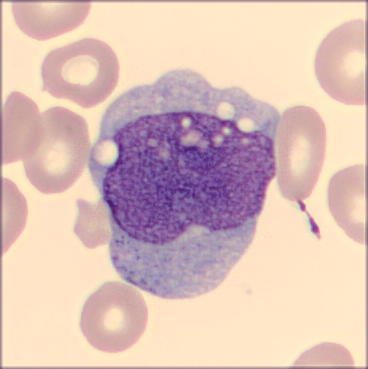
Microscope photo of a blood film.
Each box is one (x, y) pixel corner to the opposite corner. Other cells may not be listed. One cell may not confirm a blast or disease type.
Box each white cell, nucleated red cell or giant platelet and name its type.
Monoblast: (89, 63) to (276, 303)